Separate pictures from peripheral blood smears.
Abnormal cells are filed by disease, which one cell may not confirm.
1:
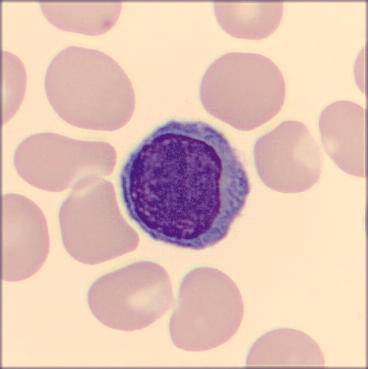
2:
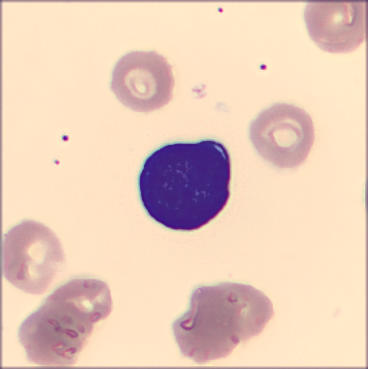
1: lymphocyte
2: lymphoblast